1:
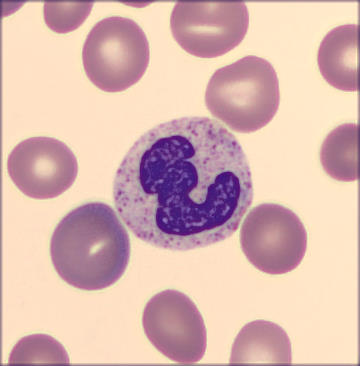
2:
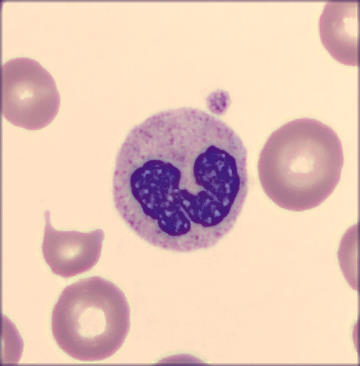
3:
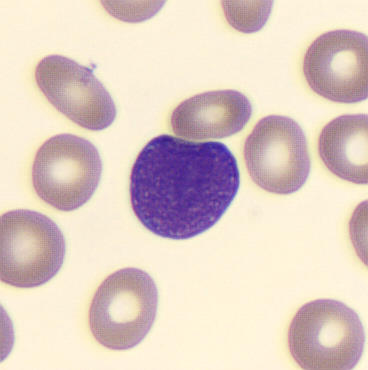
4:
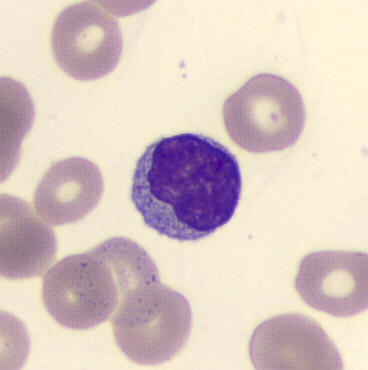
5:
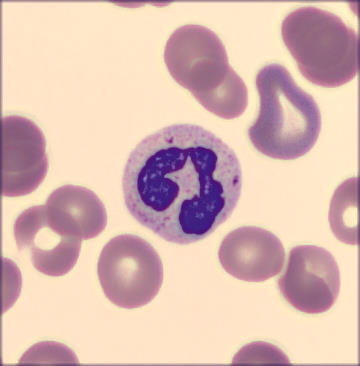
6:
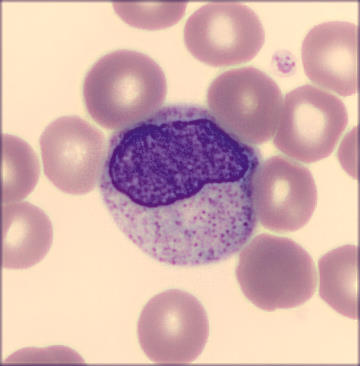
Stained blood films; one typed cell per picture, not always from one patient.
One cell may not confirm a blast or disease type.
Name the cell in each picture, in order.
1: neutrophil
2: neutrophil
3: lymphoblast
4: lymphocyte
5: neutrophil
6: metamyelocyte